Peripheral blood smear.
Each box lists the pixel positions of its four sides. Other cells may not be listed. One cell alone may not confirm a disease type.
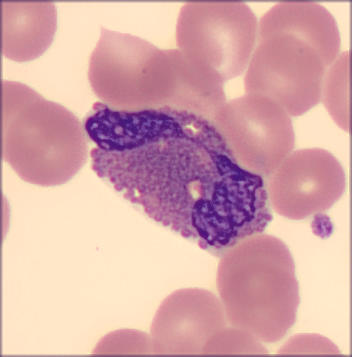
Eosinophil: left=84, top=102, right=272, bottom=258